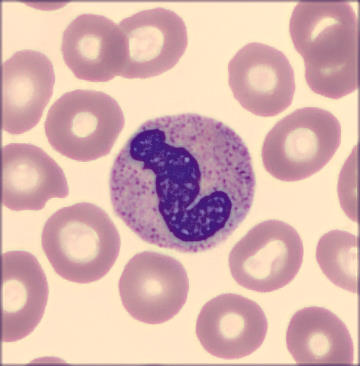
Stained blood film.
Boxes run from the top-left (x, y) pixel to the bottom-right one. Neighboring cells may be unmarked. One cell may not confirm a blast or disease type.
Neutrophil: (107, 111) to (256, 256)